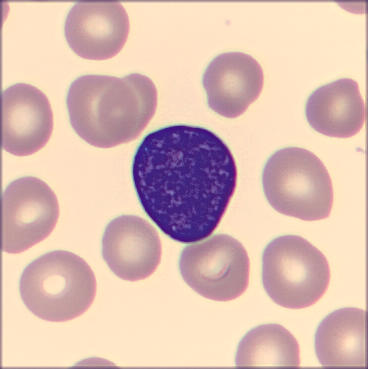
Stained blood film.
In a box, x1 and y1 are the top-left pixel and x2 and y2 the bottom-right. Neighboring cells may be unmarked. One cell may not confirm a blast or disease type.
Lymphoblast: x1=130 y1=121 x2=238 y2=242